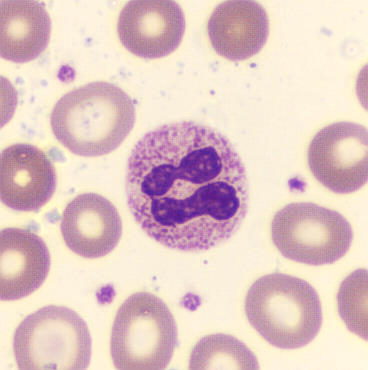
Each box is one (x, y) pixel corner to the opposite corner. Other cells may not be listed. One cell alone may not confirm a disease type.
Blood smear, cell morphology.
(123, 118) to (252, 254): neutrophil